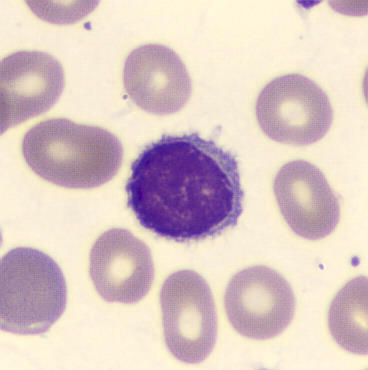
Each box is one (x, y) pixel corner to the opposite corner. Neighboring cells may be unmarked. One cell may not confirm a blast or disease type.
Microscope photo of a blood film.
Lymphocyte: (125, 129) to (246, 243)